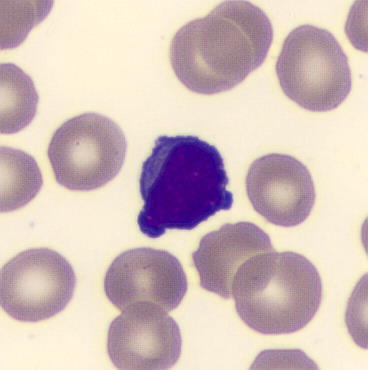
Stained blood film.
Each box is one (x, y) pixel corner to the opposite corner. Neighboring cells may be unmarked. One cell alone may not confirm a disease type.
Lymphocyte: (135, 130) to (232, 237)